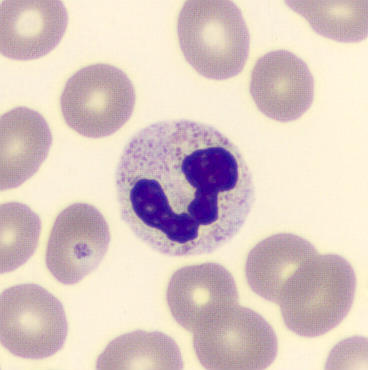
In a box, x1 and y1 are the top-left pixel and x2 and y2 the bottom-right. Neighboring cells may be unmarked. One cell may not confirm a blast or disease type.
Microscope photo of a blood film.
Neutrophil: x1=113 y1=117 x2=255 y2=260